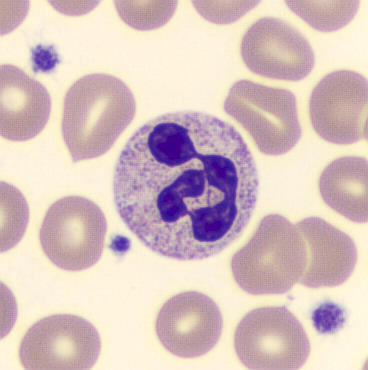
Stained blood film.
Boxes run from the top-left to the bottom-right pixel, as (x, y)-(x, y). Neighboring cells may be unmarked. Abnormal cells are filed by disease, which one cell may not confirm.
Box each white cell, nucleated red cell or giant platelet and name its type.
Neutrophil: (111, 108)-(261, 263)